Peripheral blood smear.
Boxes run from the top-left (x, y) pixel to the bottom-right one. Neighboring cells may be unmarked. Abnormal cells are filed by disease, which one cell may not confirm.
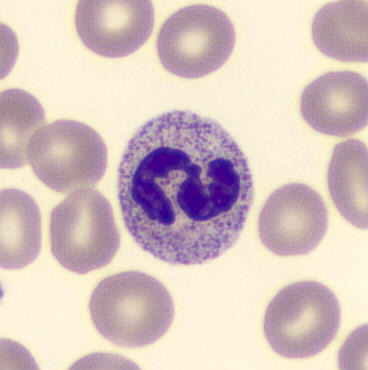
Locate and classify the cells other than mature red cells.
Neutrophil: (114, 108) to (257, 268)